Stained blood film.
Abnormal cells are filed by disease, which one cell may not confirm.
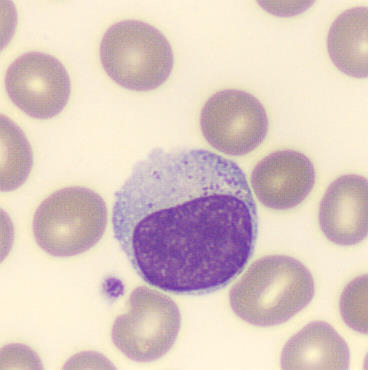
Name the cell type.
Large granular lymphocyte.